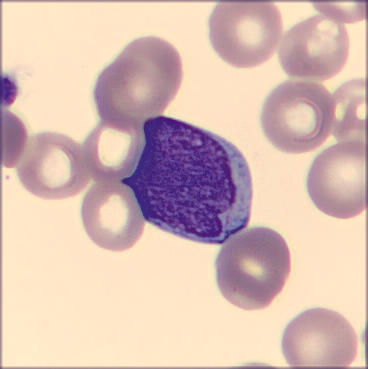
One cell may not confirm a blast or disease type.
Blood smear, cell morphology.
The cell is an undifferentiated blast.